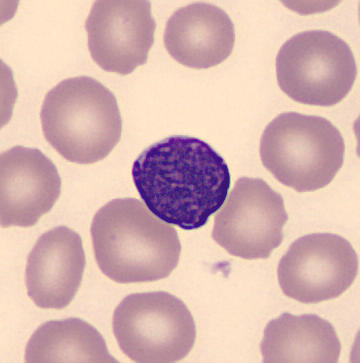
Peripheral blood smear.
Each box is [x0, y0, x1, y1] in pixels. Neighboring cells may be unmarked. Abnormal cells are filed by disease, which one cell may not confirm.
Follicular lymphoma cell: [131, 132, 232, 230]